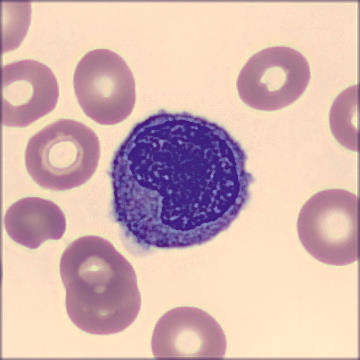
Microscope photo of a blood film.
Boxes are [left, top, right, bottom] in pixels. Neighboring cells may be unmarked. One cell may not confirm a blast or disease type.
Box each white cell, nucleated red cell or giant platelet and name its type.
Monocyte: [107, 108, 254, 254]